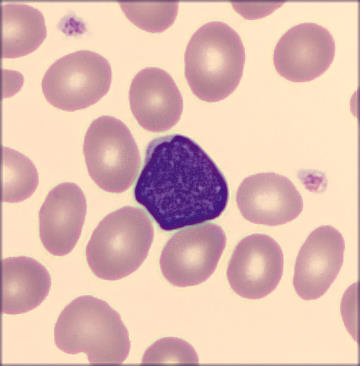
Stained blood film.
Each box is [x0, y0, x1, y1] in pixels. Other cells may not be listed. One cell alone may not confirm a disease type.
Lymphoblast: [133, 133, 229, 230]